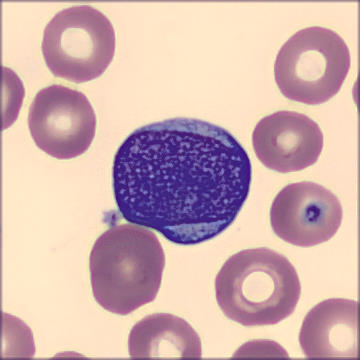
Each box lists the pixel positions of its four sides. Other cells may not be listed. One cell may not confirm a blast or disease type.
Microscope photo of a blood film.
left=111, top=114, right=253, bottom=247: undifferentiated blast